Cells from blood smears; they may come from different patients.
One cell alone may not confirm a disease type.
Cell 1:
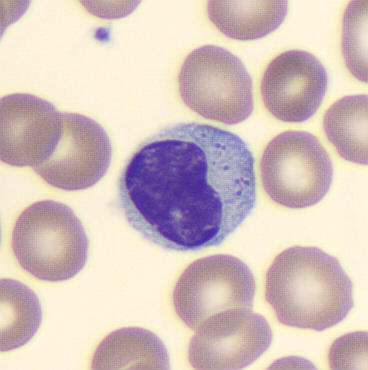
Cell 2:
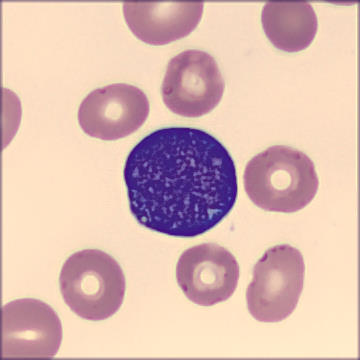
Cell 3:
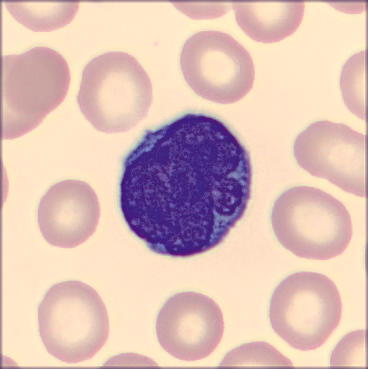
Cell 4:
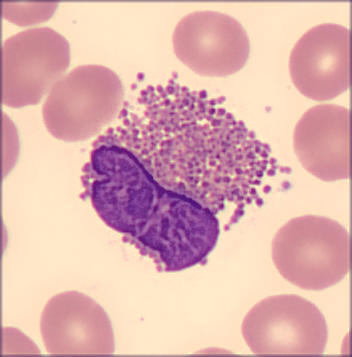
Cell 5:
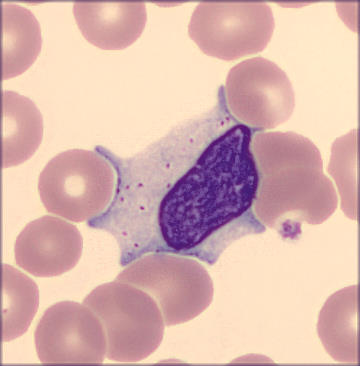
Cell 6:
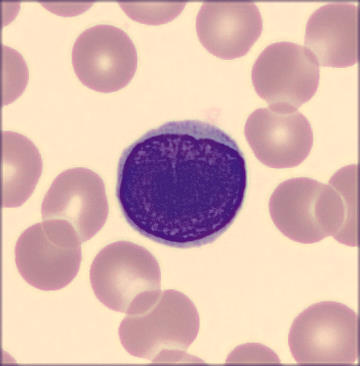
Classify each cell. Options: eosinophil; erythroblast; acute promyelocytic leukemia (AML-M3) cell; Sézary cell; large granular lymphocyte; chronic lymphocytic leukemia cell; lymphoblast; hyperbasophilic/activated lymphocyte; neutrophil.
Cell 1: large granular lymphocyte
Cell 2: lymphoblast
Cell 3: Sézary cell
Cell 4: eosinophil
Cell 5: large granular lymphocyte
Cell 6: Sézary cell